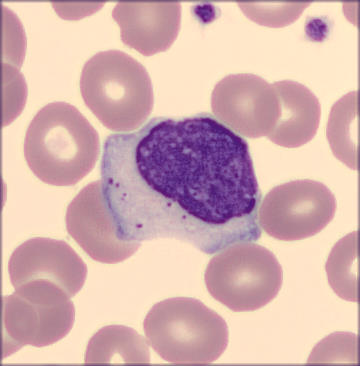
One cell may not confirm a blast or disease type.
Microscope photo of a blood film.
This is a large granular lymphocyte.